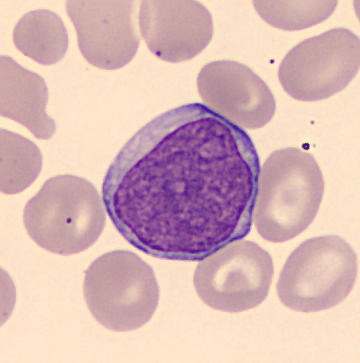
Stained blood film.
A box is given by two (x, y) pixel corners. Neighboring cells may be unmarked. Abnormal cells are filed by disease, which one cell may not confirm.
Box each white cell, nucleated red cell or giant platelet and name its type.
Mantle cell lymphoma cell: (101, 103)-(260, 262)